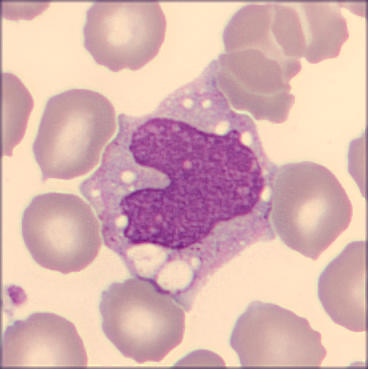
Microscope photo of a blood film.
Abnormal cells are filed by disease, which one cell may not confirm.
Monocyte.